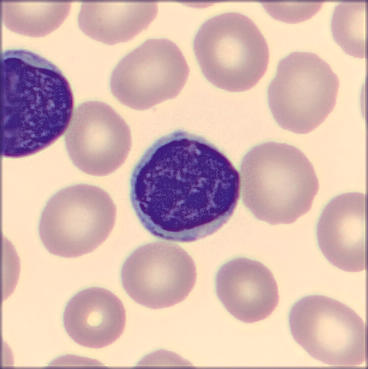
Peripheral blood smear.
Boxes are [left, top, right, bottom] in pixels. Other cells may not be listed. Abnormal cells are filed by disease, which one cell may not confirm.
Chronic lymphocytic leukemia cell: [0, 46, 88, 152]
Chronic lymphocytic leukemia cell: [128, 128, 240, 243]